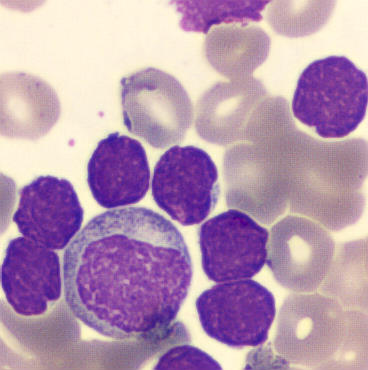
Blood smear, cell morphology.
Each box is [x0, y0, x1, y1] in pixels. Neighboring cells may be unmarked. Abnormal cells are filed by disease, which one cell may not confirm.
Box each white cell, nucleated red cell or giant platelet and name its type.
Lysed cell: [0, 236, 52, 315]
Follicular lymphoma cell: [23, 159, 84, 246]
Myelocyte: [64, 227, 187, 333]
Follicular lymphoma cell: [85, 132, 149, 208]
Follicular lymphoma cell: [150, 145, 223, 224]
Follicular lymphoma cell: [188, 287, 273, 347]
Follicular lymphoma cell: [197, 209, 268, 283]
Follicular lymphoma cell: [291, 52, 366, 138]
8 cells are marked: follicular lymphoma cell (6), lysed cell (1) and myelocyte (1).